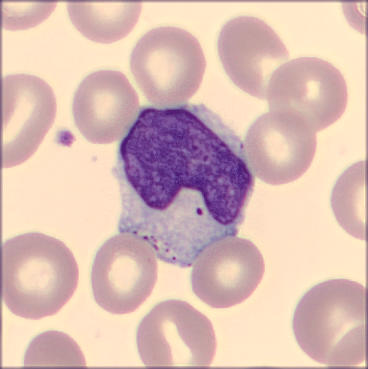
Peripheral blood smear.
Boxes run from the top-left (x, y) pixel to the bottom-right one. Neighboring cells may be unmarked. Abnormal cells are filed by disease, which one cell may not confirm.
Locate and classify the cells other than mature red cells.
Large granular lymphocyte: (112, 102) to (253, 268)